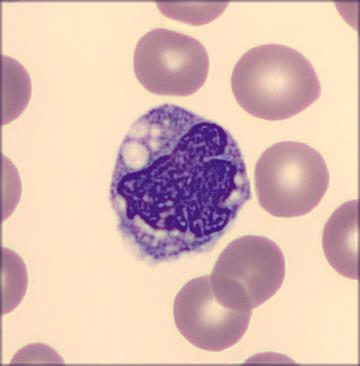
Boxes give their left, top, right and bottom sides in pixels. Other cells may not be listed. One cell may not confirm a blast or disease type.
Microscope photo of a blood film.
Monocyte: left=108, top=101, right=249, bottom=264